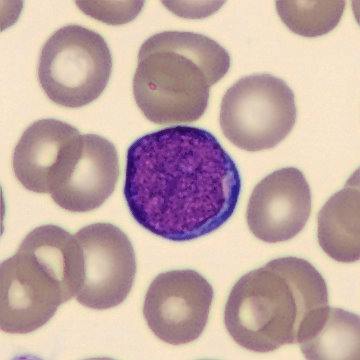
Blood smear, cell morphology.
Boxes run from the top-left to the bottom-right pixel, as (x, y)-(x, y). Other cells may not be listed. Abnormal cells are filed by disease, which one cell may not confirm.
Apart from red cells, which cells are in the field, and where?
Undifferentiated blast: (121, 121)-(244, 246)